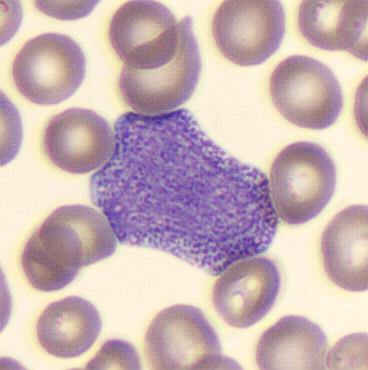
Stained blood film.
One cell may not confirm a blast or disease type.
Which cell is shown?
The cell is a promyelocyte.